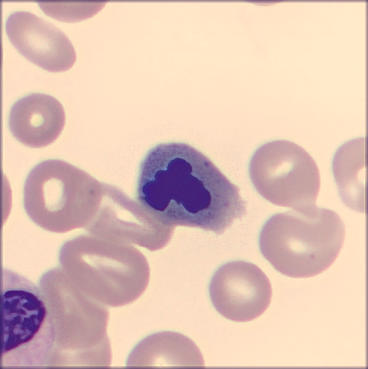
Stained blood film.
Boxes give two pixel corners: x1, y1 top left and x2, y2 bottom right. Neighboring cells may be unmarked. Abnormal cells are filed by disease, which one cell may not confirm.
Erythroblast: x1=133 y1=138 x2=242 y2=232